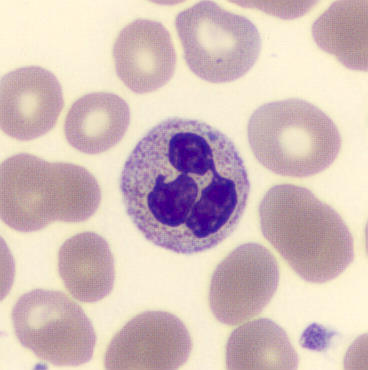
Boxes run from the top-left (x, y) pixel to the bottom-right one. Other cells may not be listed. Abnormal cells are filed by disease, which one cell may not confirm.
Peripheral blood smear.
(118, 115) to (253, 258): neutrophil